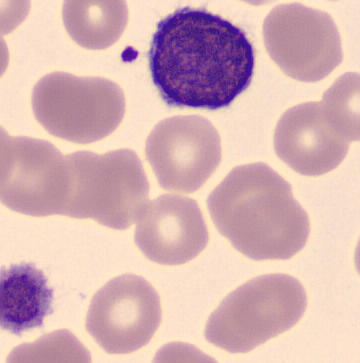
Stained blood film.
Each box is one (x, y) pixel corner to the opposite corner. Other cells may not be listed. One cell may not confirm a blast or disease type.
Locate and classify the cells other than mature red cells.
Lymphocyte: (146, 3) to (256, 111)